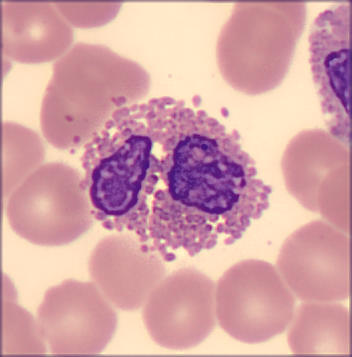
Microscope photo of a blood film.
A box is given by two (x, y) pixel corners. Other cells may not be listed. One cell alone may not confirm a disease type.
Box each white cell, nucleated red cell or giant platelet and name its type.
Eosinophil: (81, 98)-(265, 262)
Eosinophil: (307, 5)-(351, 160)